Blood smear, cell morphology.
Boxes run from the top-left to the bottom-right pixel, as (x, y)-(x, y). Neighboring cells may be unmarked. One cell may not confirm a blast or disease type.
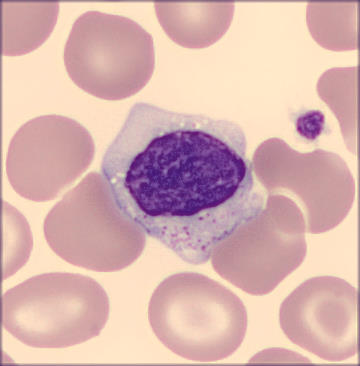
Large granular lymphocyte: (101, 101)-(253, 266)